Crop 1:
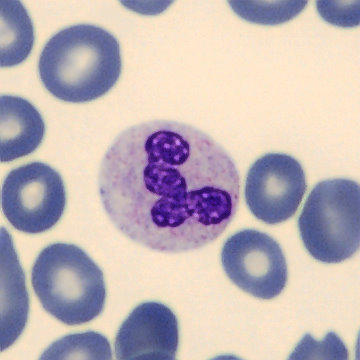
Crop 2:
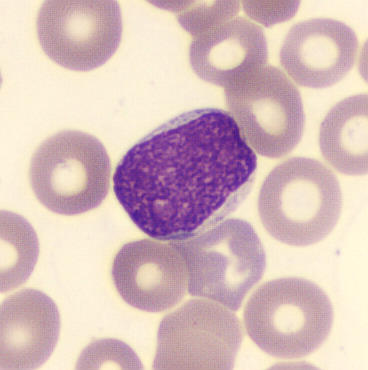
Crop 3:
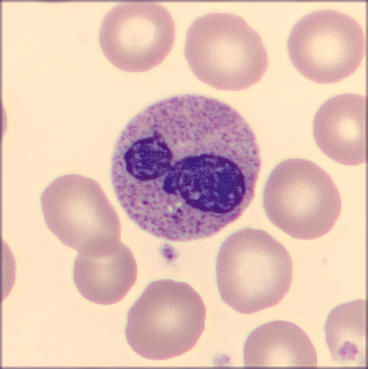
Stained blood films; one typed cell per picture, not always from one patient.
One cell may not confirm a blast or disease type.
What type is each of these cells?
Crop 1: neutrophil
Crop 2: undifferentiated blast
Crop 3: neutrophil